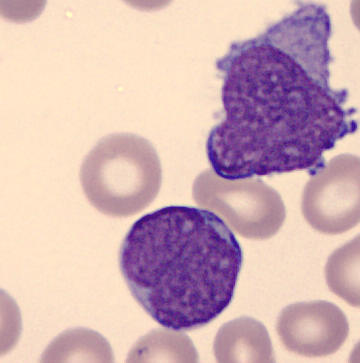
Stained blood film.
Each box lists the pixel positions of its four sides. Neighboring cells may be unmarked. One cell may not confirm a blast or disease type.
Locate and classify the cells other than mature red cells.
Lymphoblast: left=118, top=204, right=244, bottom=329
Lymphoblast: left=204, top=3, right=356, bottom=180